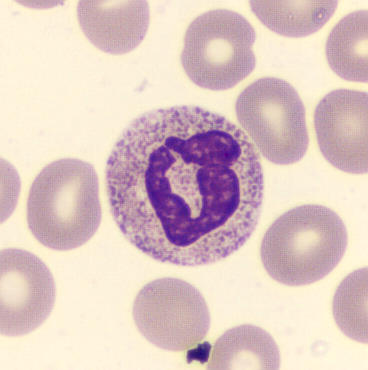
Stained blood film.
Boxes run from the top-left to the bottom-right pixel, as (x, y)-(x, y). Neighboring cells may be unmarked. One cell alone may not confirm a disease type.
Neutrophil: (103, 102)-(265, 269)